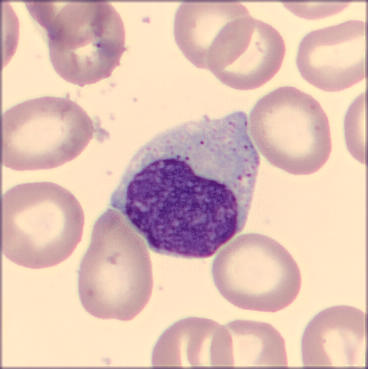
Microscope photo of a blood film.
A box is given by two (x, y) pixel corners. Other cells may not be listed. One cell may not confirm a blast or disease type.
Large granular lymphocyte: (107, 115)-(259, 261)